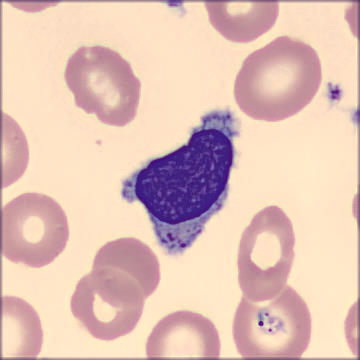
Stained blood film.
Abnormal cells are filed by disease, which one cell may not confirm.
The cell is a large granular lymphocyte.